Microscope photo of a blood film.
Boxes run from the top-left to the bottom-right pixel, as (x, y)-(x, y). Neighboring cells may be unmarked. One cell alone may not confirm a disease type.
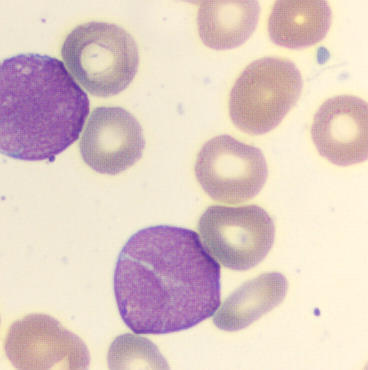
(0, 51)-(91, 165): lymphoblast
(110, 221)-(223, 337): lymphoblast